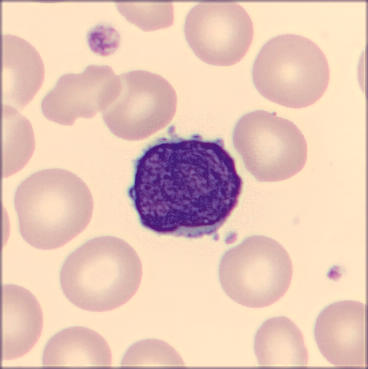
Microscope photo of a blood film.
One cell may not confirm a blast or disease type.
Sézary cell.